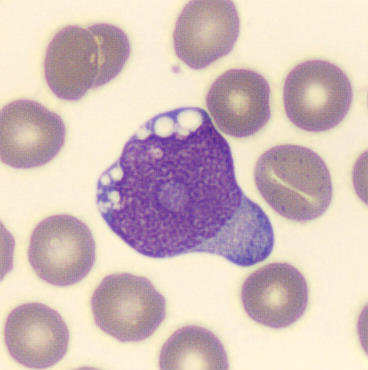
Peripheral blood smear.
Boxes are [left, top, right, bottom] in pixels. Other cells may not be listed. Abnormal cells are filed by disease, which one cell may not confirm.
[92, 104, 270, 269]: undifferentiated blast